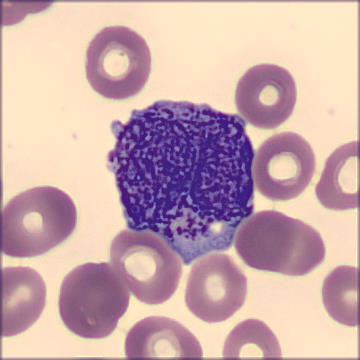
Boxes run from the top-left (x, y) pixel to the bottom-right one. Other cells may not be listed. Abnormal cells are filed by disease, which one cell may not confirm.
Peripheral blood smear.
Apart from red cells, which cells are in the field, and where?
Acute promyelocytic leukemia (AML-M3) cell: (107, 98) to (256, 263)